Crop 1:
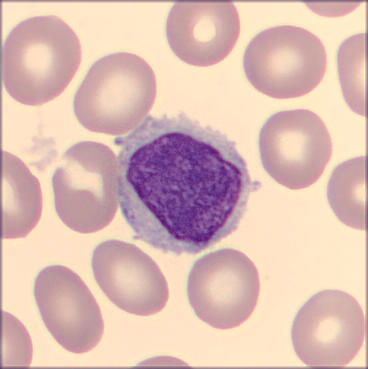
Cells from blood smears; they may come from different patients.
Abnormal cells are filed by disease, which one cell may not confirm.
Lymphocyte.
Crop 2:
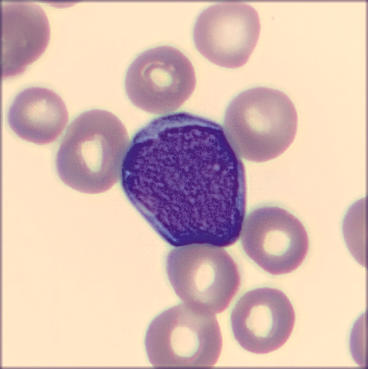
Undifferentiated blast.
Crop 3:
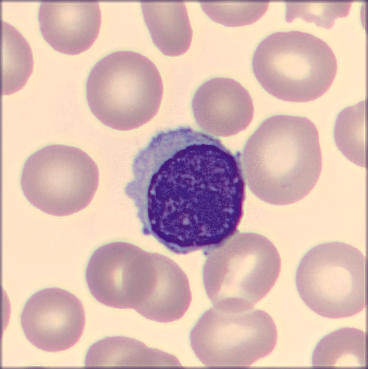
Chronic lymphocytic leukemia cell.
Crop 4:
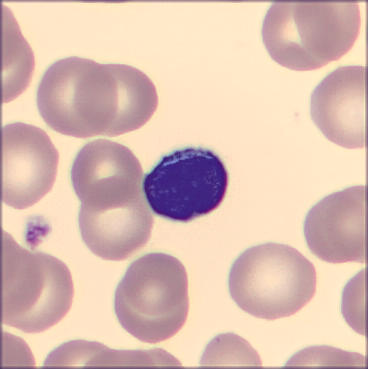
Lymphocyte.